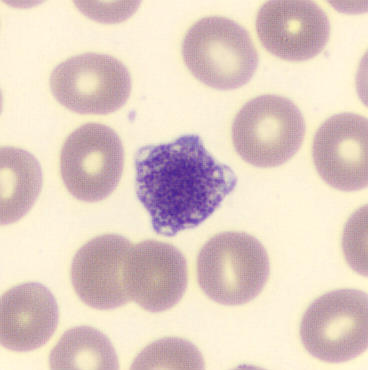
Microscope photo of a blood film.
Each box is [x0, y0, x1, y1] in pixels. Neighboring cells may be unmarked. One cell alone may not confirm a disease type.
Giant platelet: [131, 129, 231, 238]